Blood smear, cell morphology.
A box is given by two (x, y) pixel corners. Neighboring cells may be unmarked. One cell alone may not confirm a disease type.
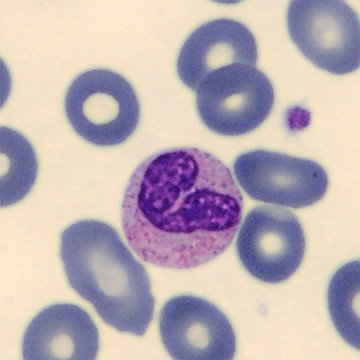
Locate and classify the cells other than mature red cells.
Neutrophil: (121, 144)-(244, 271)